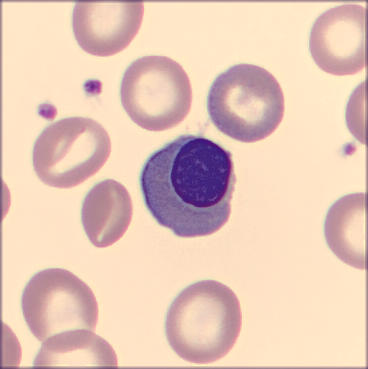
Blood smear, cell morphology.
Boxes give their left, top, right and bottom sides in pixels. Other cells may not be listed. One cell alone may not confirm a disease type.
left=139, top=133, right=236, bottom=238: erythroblast